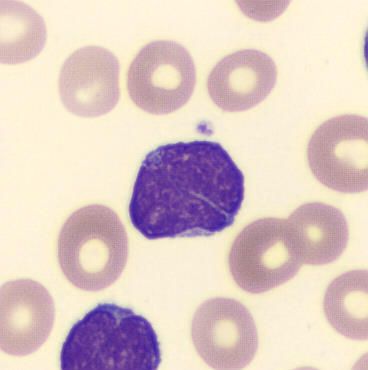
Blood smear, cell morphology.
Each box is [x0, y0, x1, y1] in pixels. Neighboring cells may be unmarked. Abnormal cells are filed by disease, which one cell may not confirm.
Mantle cell lymphoma cell: [127, 136, 247, 242]